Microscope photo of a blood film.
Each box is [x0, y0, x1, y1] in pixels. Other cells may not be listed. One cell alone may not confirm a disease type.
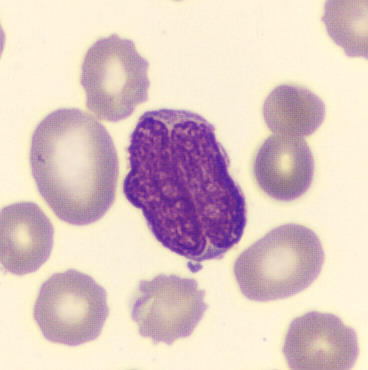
Acute promyelocytic leukemia (AML-M3) cell: [122, 104, 249, 263]